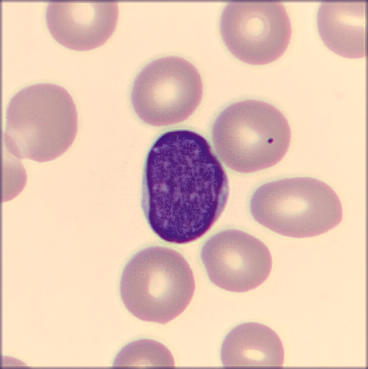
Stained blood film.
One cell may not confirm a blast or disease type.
This is a lymphoblast.